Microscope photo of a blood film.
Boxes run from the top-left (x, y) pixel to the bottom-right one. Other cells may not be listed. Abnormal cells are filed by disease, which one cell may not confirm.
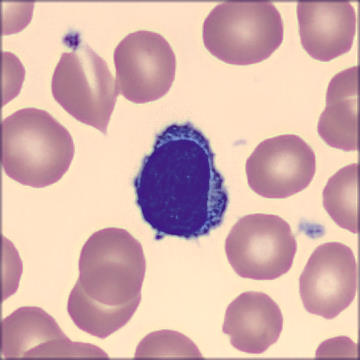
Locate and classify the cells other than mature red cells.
Chronic lymphocytic leukemia cell: (132, 121) to (228, 241)